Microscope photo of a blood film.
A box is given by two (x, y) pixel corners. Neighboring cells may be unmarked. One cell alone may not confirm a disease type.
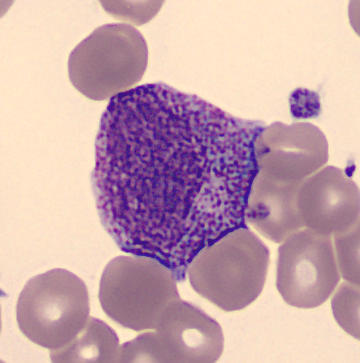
(89, 79)-(260, 280): promyelocyte